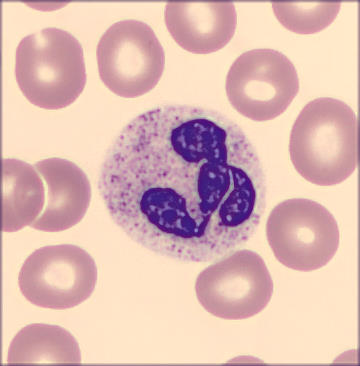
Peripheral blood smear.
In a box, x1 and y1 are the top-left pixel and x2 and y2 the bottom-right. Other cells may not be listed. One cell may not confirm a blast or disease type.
Neutrophil: x1=97 y1=101 x2=266 y2=264